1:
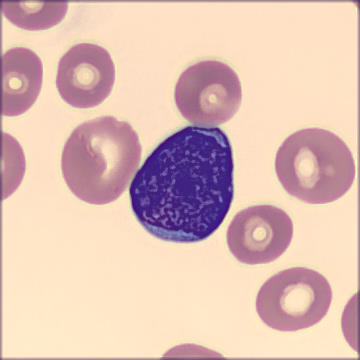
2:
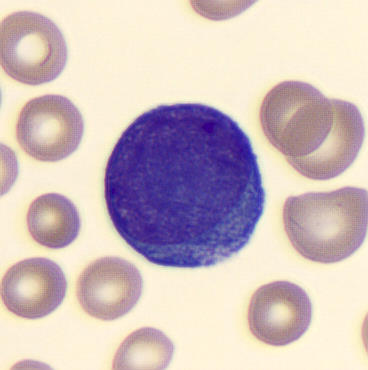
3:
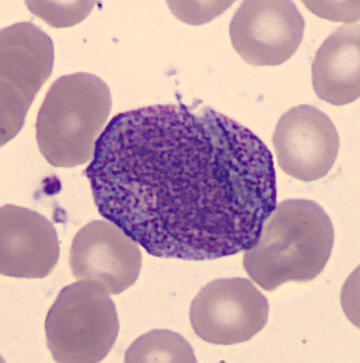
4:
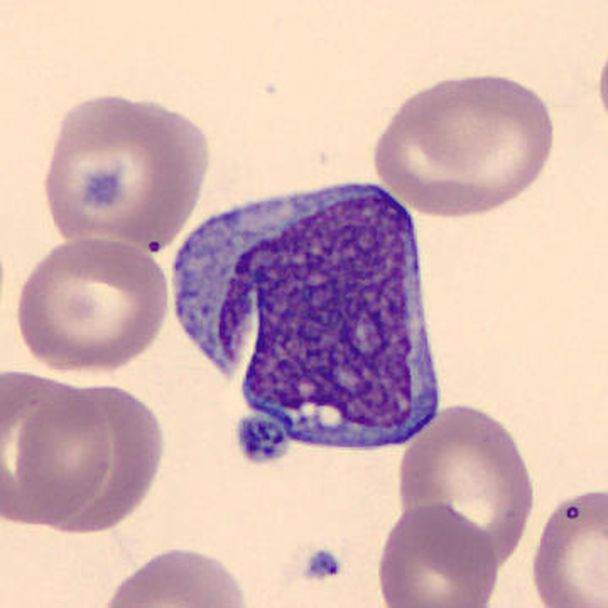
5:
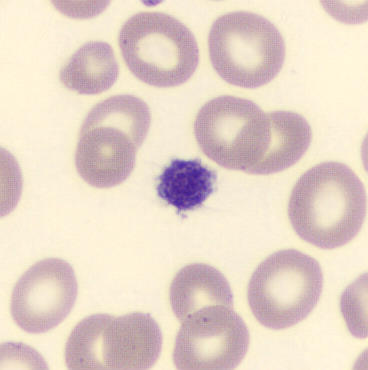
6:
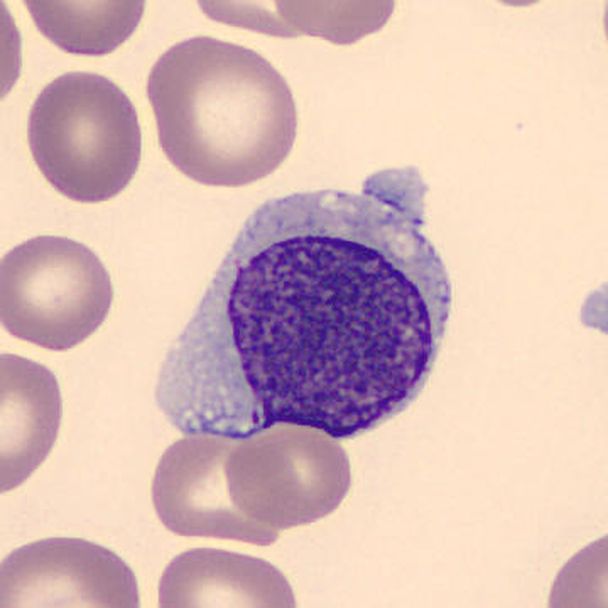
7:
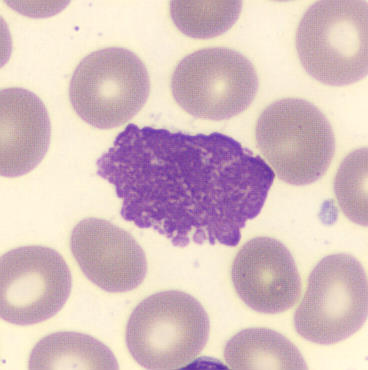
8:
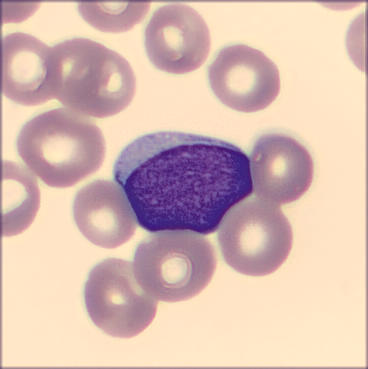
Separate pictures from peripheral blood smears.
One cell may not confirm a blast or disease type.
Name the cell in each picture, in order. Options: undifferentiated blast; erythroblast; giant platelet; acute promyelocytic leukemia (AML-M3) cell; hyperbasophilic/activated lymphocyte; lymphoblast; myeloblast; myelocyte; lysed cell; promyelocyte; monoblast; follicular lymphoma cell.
1: lymphoblast
2: monoblast
3: promyelocyte
4: myeloblast
5: giant platelet
6: monoblast
7: lysed cell
8: undifferentiated blast